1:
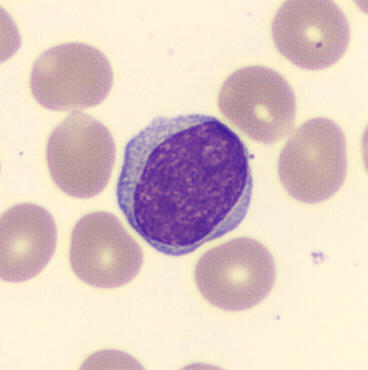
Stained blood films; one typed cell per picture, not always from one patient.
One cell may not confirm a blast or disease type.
Hyperbasophilic/activated lymphocyte.
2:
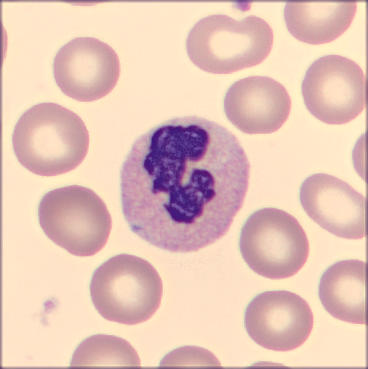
Neutrophil.
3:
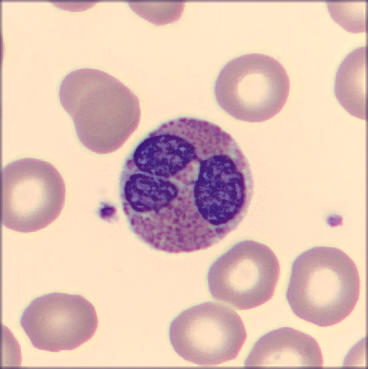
Eosinophil.
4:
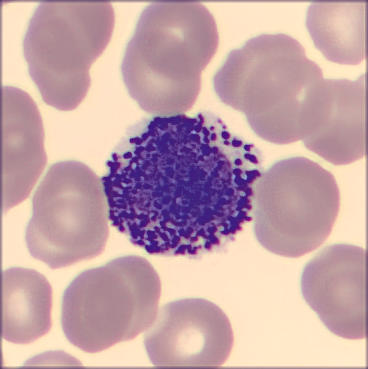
Basophil.
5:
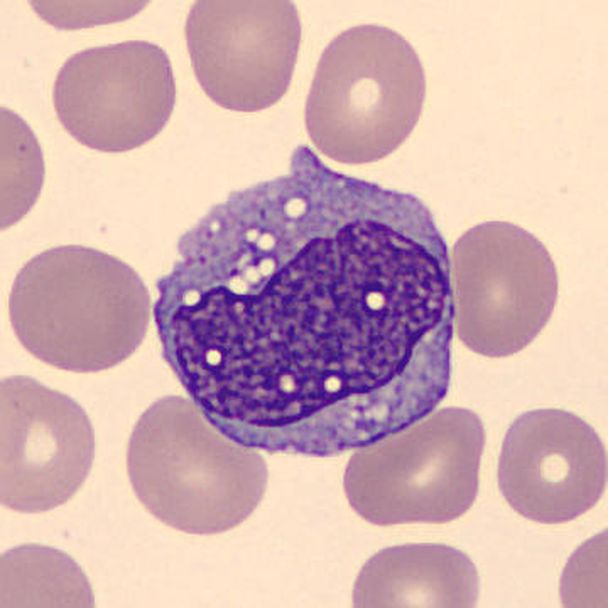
Monoblast.
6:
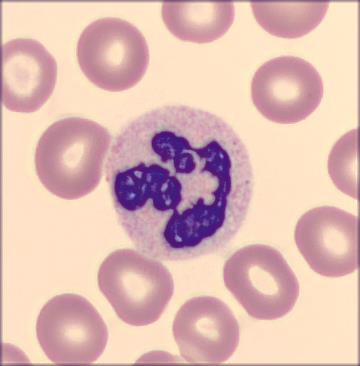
Neutrophil.
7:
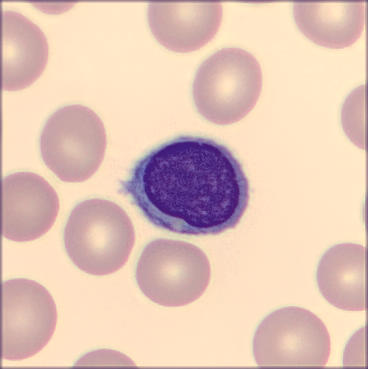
Lymphocyte.
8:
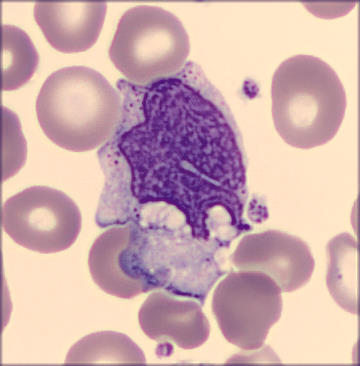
Monocyte.